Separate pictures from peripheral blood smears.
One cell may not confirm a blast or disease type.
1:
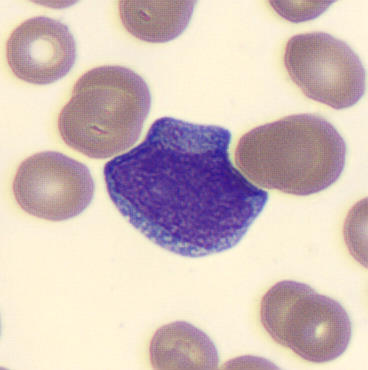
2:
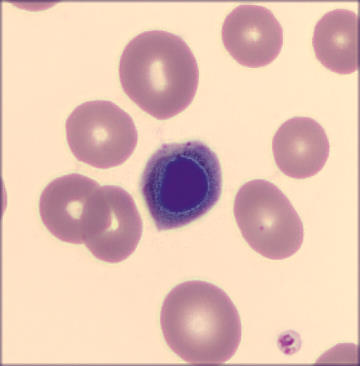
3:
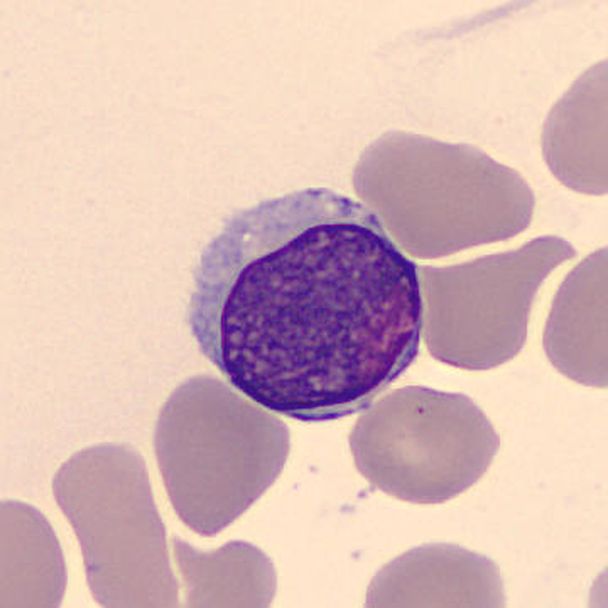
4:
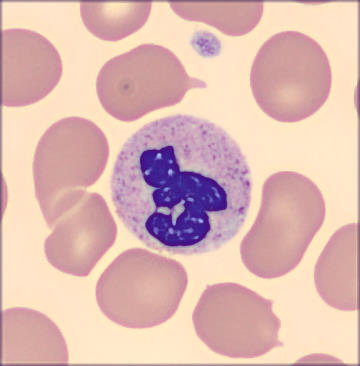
1: myeloblast
2: erythroblast
3: marginal zone lymphoma cell
4: neutrophil